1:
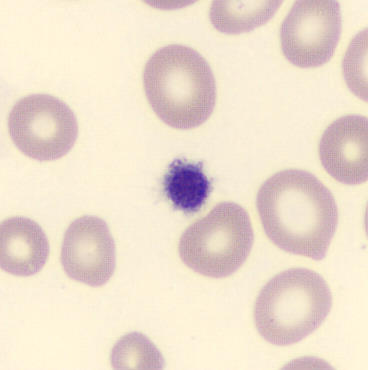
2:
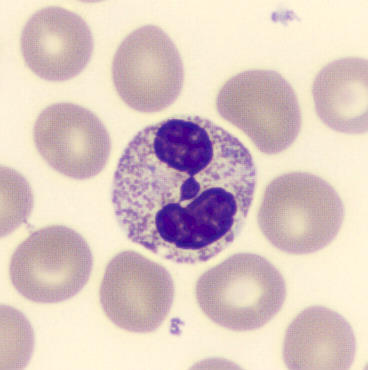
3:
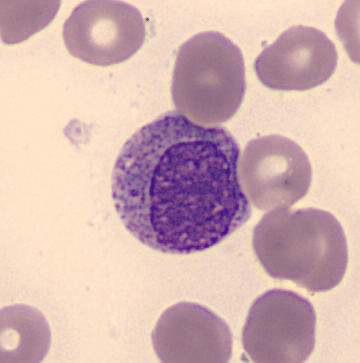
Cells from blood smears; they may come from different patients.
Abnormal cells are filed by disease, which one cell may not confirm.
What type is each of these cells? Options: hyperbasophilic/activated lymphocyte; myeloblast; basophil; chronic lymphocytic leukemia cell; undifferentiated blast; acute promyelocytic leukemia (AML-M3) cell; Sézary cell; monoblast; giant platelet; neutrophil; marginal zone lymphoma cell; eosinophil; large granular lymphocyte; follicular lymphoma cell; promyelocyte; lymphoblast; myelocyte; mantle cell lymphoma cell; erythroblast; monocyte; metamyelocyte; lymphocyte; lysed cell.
1: giant platelet
2: neutrophil
3: myelocyte